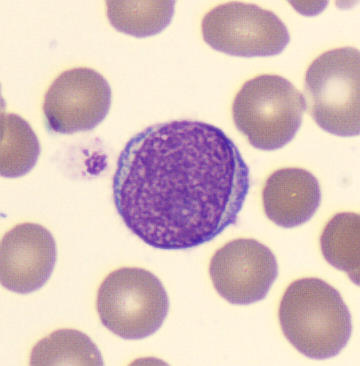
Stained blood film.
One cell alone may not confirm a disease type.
Mantle cell lymphoma cell.